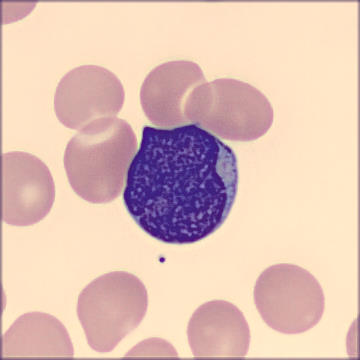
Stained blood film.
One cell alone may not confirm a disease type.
Classified as an undifferentiated blast.